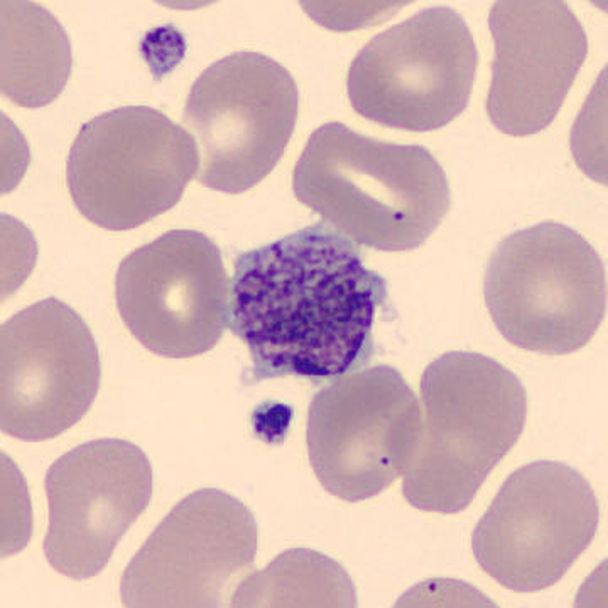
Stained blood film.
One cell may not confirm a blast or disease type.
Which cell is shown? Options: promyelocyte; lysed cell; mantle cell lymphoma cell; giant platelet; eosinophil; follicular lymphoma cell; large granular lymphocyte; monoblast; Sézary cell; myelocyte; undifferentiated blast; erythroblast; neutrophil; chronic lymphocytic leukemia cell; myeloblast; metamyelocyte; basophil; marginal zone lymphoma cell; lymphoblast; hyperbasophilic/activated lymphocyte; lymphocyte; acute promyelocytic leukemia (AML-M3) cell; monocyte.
The cell is a giant platelet.